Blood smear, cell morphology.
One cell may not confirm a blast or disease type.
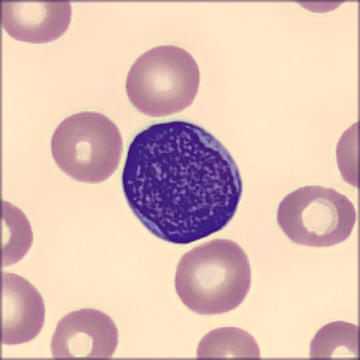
Classified as an undifferentiated blast.